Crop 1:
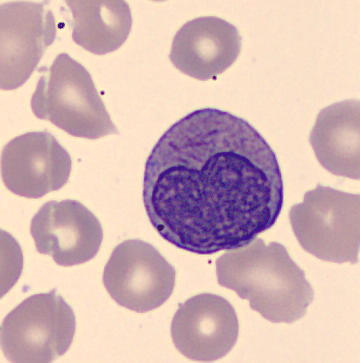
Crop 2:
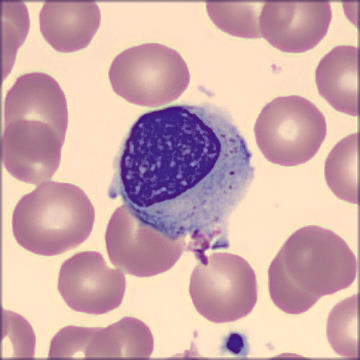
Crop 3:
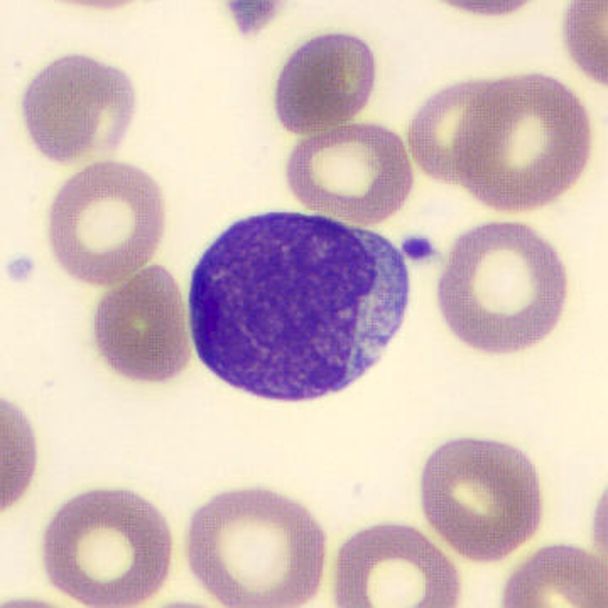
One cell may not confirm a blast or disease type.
Cells from blood smears; they may come from different patients.
Crop 1: acute promyelocytic leukemia (AML-M3) cell
Crop 2: large granular lymphocyte
Crop 3: myeloblast